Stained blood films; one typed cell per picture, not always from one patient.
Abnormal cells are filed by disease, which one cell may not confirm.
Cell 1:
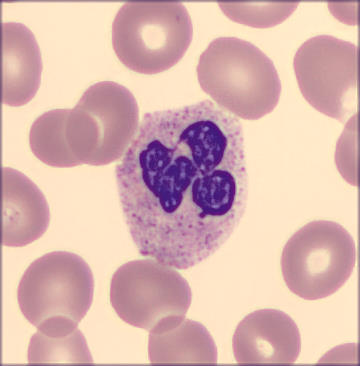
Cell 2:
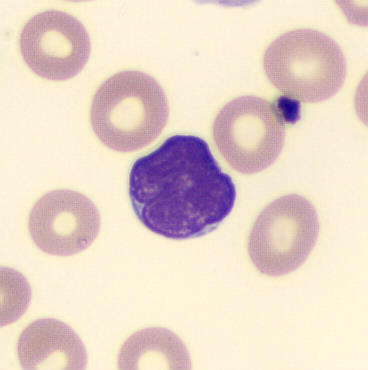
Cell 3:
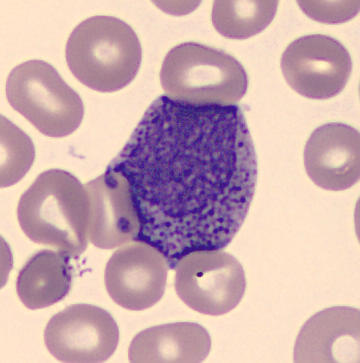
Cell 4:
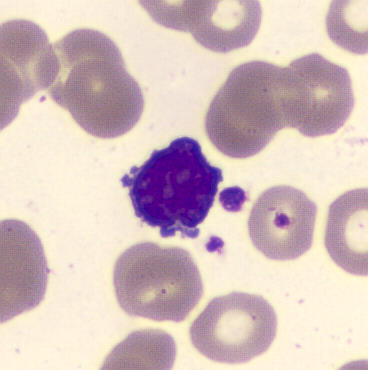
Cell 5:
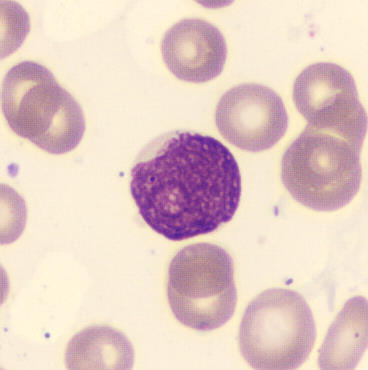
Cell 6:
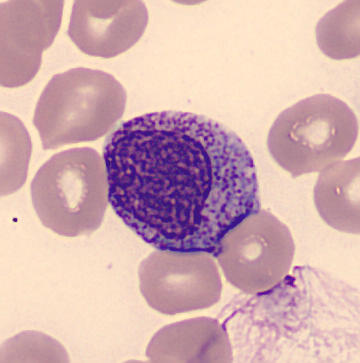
Cell 1: neutrophil
Cell 2: mantle cell lymphoma cell
Cell 3: promyelocyte
Cell 4: lymphocyte
Cell 5: lymphoblast
Cell 6: myelocyte